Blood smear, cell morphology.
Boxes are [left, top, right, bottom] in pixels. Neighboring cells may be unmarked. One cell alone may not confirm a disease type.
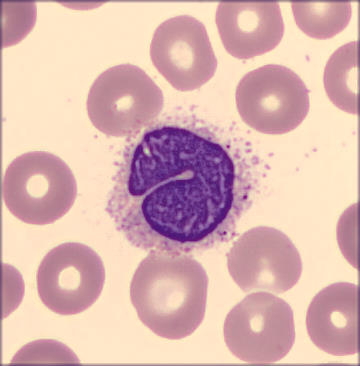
[105, 103, 255, 257]: lysed cell